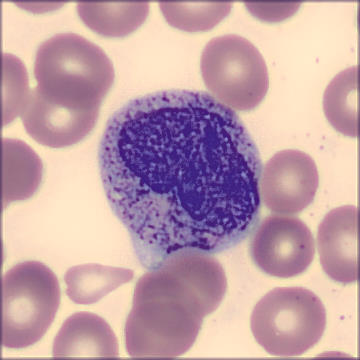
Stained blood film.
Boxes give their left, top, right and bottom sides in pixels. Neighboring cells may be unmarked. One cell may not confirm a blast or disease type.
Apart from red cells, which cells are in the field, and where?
Acute promyelocytic leukemia (AML-M3) cell: left=95, top=84, right=265, bottom=268